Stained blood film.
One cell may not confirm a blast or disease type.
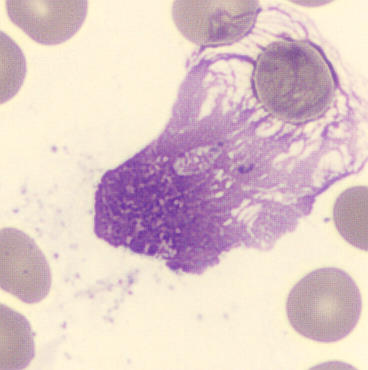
Lysed cell.